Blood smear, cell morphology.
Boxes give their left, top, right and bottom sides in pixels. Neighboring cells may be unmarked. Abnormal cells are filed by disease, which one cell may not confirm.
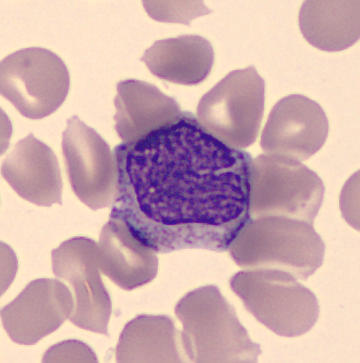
Metamyelocyte: left=108, top=115, right=253, bottom=254